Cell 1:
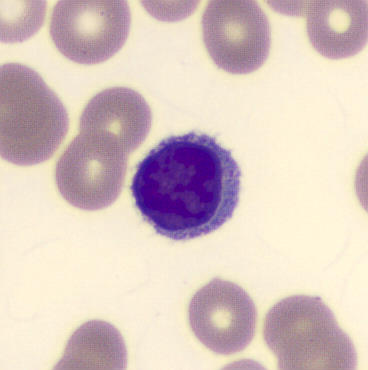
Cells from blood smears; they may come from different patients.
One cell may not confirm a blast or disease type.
Lymphocyte.
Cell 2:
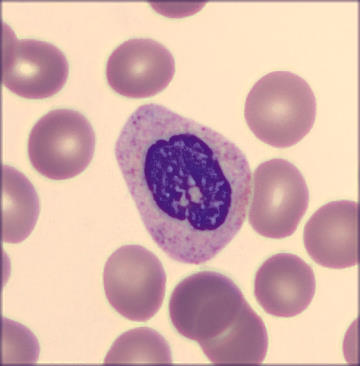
Neutrophil.
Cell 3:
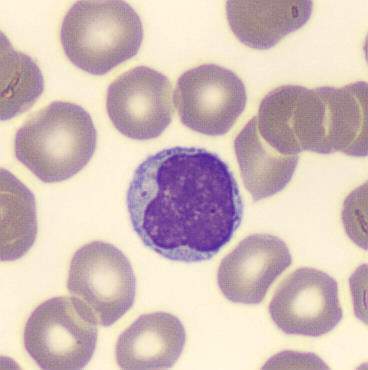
Large granular lymphocyte.